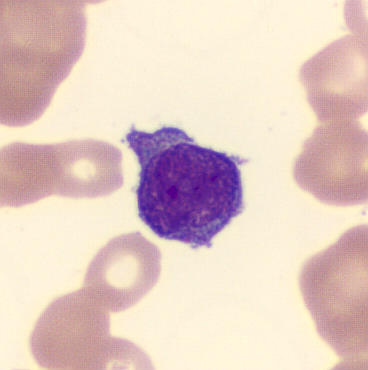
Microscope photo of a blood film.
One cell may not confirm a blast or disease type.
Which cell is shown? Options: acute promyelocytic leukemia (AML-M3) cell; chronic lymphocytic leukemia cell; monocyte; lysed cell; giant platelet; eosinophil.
This is an acute promyelocytic leukemia (AML-M3) cell.